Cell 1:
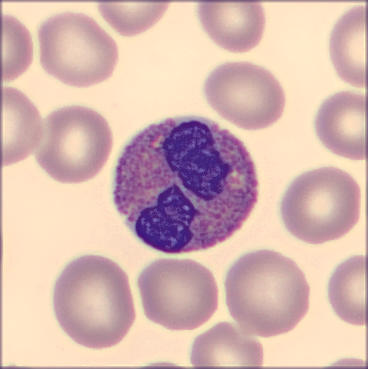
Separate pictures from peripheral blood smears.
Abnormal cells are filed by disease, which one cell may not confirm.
Eosinophil.
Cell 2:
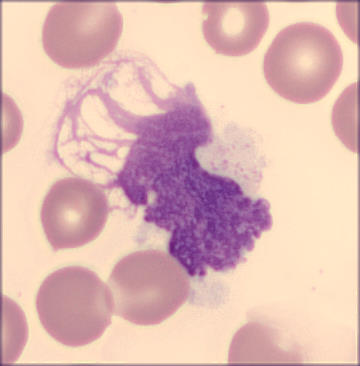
Lysed cell.
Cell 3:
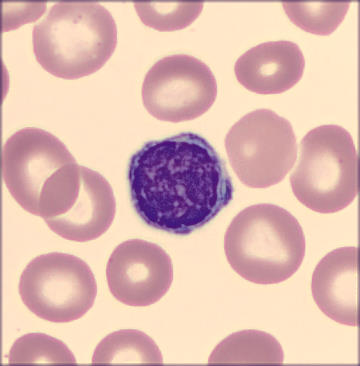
Chronic lymphocytic leukemia cell.
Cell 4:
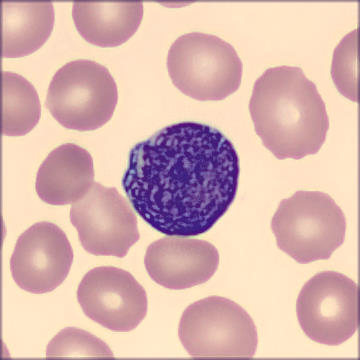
Lymphoblast.
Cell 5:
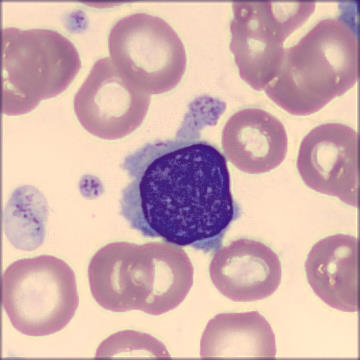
Large granular lymphocyte.
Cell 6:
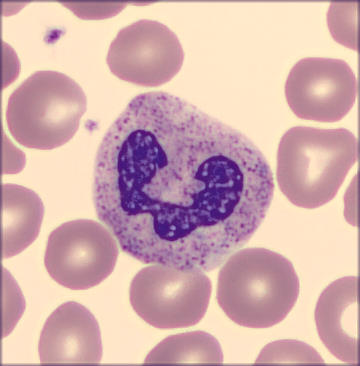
Neutrophil.